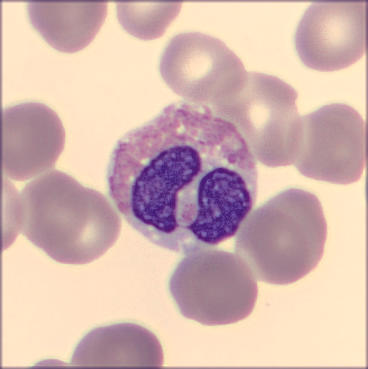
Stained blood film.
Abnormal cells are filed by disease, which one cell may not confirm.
Eosinophil.